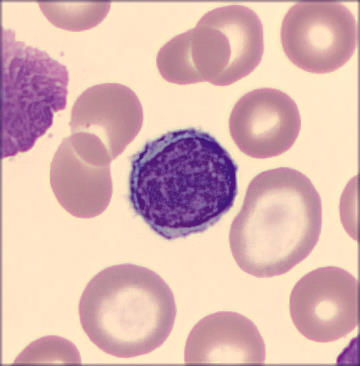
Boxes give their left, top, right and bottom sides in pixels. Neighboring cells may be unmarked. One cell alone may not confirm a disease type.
Microscope photo of a blood film.
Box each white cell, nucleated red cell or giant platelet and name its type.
Chronic lymphocytic leukemia cell: left=125, top=124, right=239, bottom=240
Chronic lymphocytic leukemia cell: left=331, top=326, right=359, bottom=365